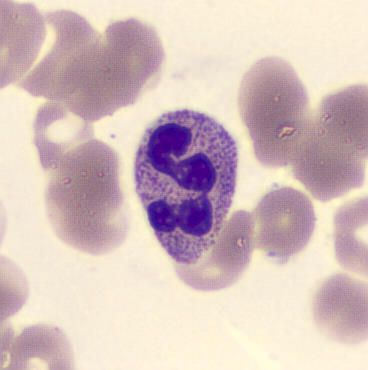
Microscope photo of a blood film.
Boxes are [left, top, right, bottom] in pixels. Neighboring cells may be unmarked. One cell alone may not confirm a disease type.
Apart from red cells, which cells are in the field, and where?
Neutrophil: [129, 105, 244, 270]